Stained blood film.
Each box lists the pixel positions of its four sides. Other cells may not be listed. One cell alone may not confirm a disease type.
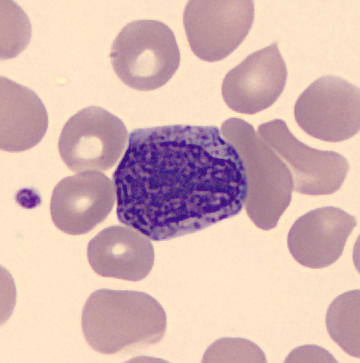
Myelocyte: left=111, top=121, right=250, bottom=243